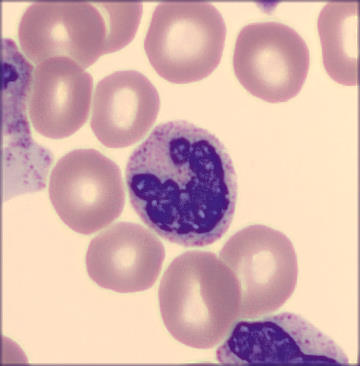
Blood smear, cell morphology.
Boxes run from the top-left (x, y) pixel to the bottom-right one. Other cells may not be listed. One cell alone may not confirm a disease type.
Neutrophil: (124, 119) to (238, 247)